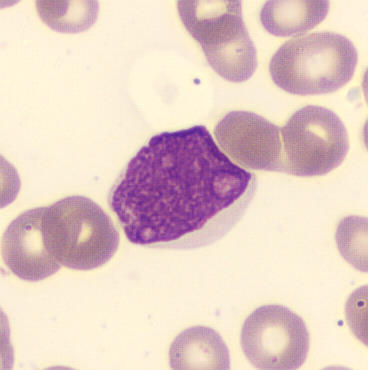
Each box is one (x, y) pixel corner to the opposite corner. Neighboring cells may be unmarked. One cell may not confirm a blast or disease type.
Stained blood film.
Lymphoblast: (105, 122) to (258, 254)